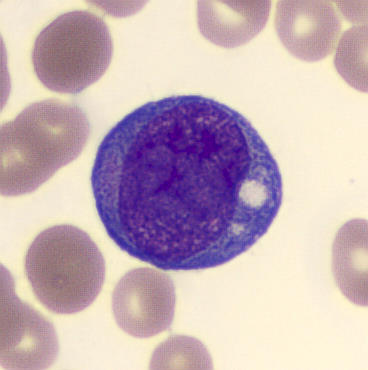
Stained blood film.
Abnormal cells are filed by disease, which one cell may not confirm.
Cell type: monoblast.